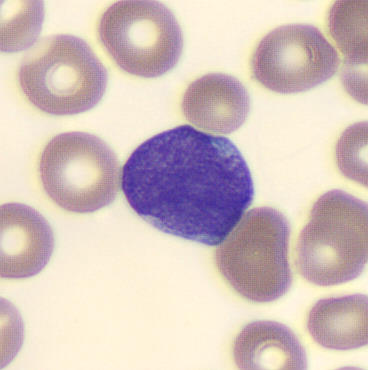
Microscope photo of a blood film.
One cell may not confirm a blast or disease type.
Undifferentiated blast.